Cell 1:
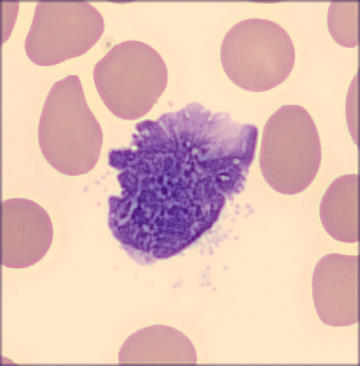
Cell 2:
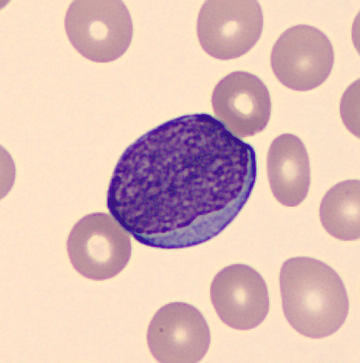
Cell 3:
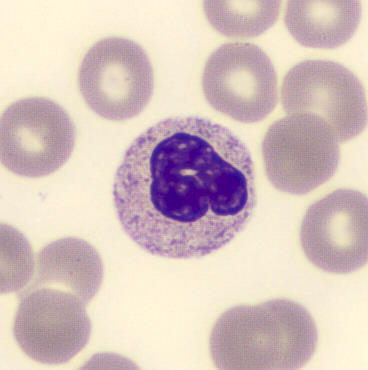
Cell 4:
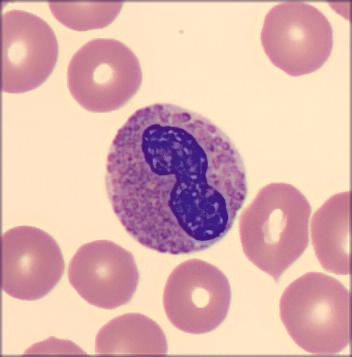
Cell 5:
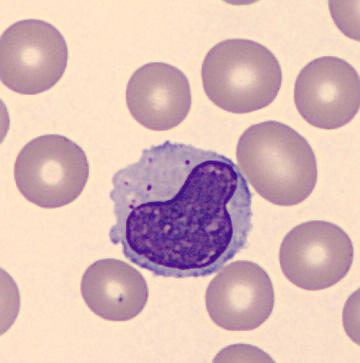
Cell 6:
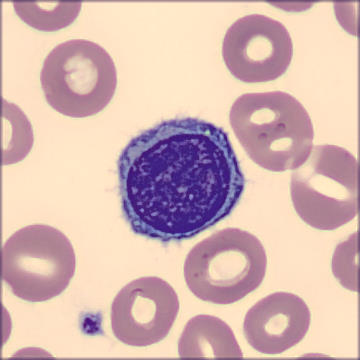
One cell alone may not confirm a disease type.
Stained blood films; one typed cell per picture, not always from one patient.
Cell 1: lysed cell
Cell 2: lymphoblast
Cell 3: neutrophil
Cell 4: eosinophil
Cell 5: large granular lymphocyte
Cell 6: mantle cell lymphoma cell